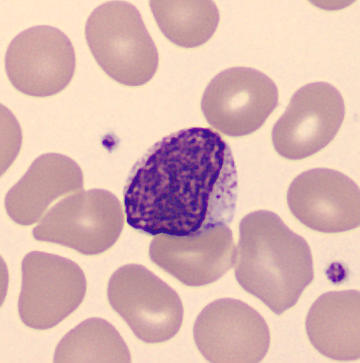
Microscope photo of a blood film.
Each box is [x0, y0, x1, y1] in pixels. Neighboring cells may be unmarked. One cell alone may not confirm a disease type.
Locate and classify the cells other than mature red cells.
Myelocyte: [123, 125, 237, 251]